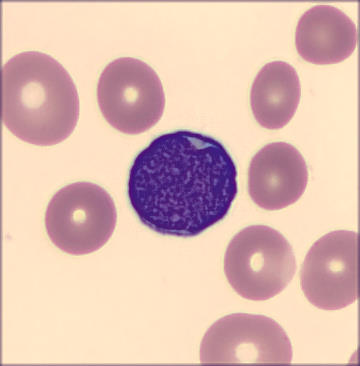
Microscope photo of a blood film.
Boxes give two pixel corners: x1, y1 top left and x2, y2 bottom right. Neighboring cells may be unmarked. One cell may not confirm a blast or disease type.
x1=125 y1=127 x2=239 y2=238: lymphoblast